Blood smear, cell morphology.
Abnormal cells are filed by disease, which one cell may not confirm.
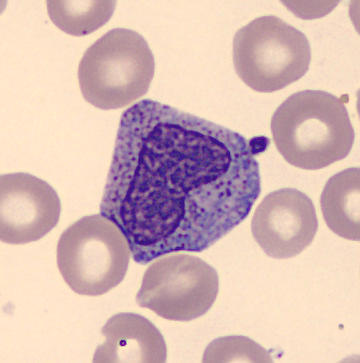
Metamyelocyte.